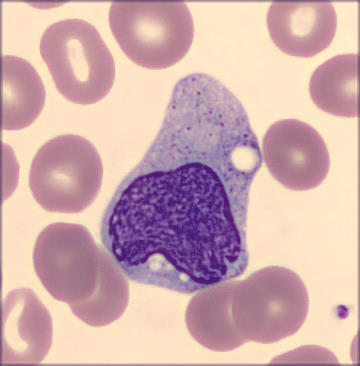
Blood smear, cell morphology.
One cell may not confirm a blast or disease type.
The cell is a monocyte.